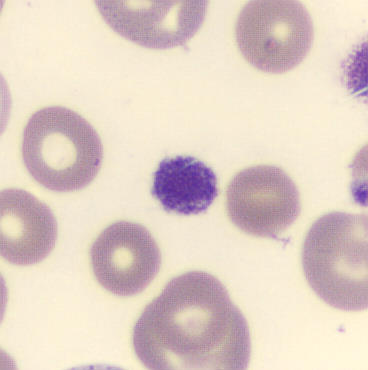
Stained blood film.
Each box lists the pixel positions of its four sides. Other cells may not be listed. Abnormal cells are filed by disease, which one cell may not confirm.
Giant platelet: left=149, top=154, right=219, bottom=217